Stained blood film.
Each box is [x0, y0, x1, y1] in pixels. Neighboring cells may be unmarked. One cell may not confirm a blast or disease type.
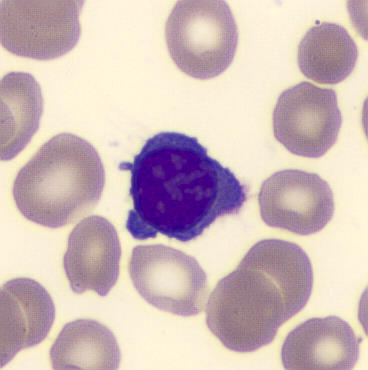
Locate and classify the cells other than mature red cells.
Lymphocyte: [125, 128, 246, 242]